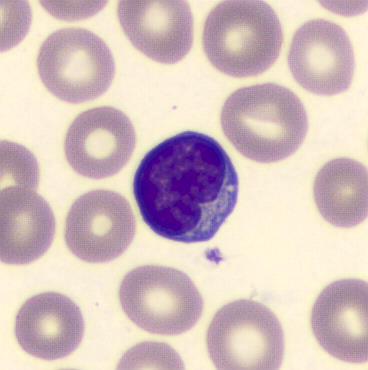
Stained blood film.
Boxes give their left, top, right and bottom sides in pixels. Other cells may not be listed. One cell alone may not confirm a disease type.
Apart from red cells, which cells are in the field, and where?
Lymphocyte: left=131, top=126, right=241, bottom=245